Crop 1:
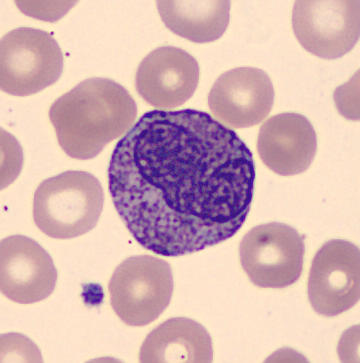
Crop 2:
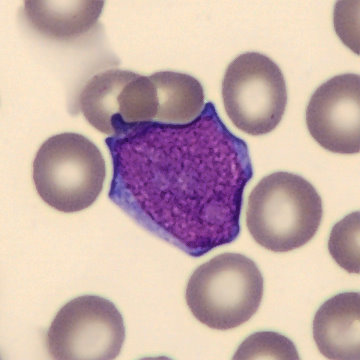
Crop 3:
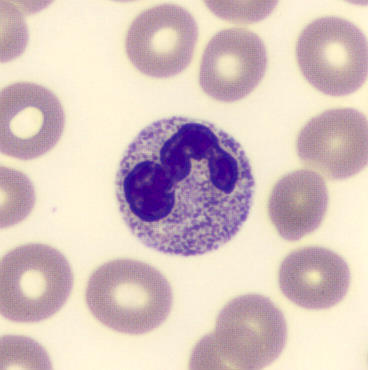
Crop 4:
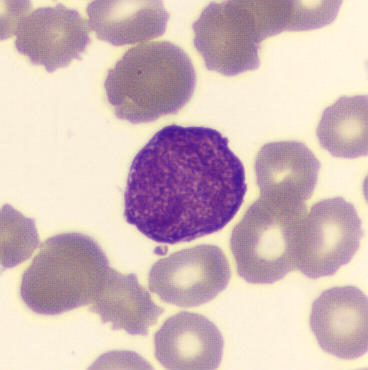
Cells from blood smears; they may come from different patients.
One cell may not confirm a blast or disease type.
Crop 1: neutrophil
Crop 2: undifferentiated blast
Crop 3: neutrophil
Crop 4: acute promyelocytic leukemia (AML-M3) cell